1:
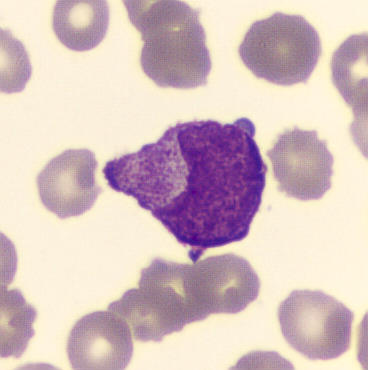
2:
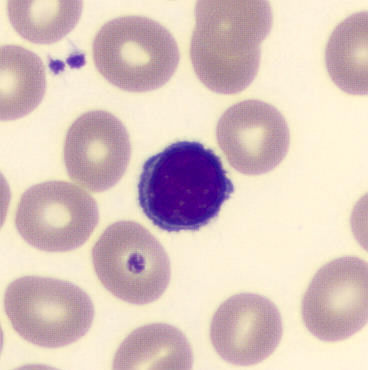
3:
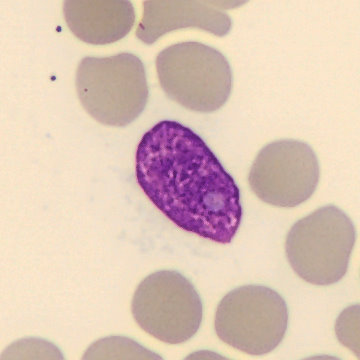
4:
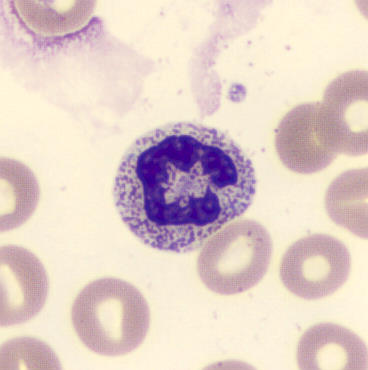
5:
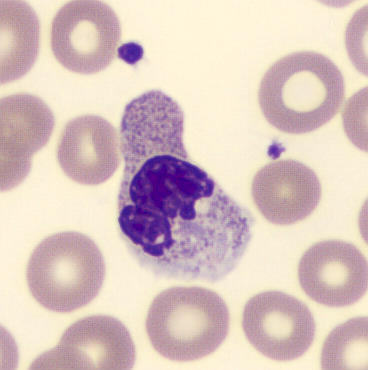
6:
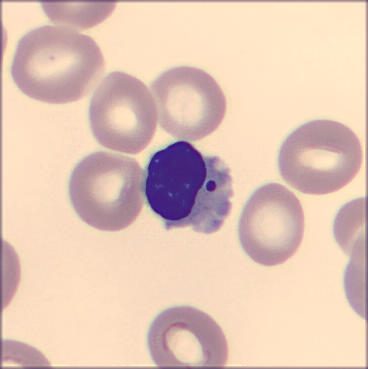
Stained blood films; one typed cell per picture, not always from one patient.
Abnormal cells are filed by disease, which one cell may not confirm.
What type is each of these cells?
1: acute promyelocytic leukemia (AML-M3) cell
2: lymphocyte
3: lysed cell
4: neutrophil
5: neutrophil
6: erythroblast